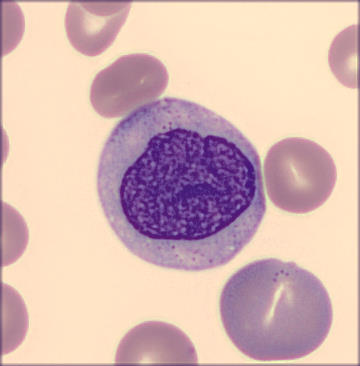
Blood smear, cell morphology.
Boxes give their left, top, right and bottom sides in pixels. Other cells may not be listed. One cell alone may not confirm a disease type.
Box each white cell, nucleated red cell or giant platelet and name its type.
Monocyte: left=93, top=96, right=267, bottom=273